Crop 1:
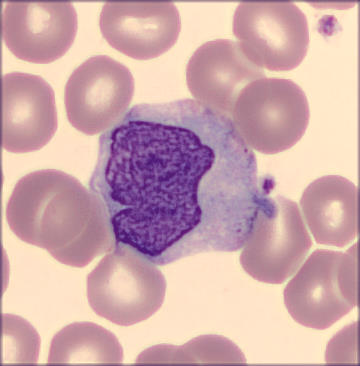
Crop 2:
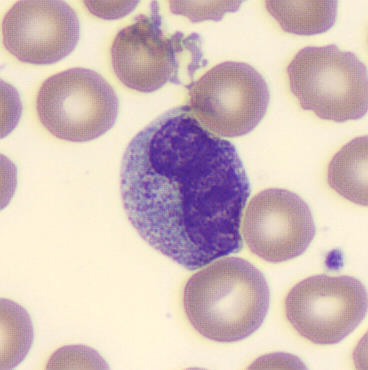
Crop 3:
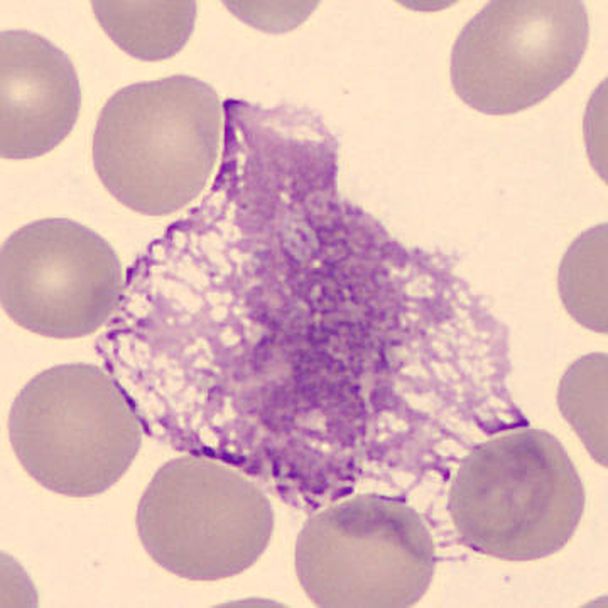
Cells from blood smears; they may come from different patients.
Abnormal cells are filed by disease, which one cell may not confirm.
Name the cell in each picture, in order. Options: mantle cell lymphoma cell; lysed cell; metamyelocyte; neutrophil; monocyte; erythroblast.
Crop 1: monocyte
Crop 2: metamyelocyte
Crop 3: lysed cell